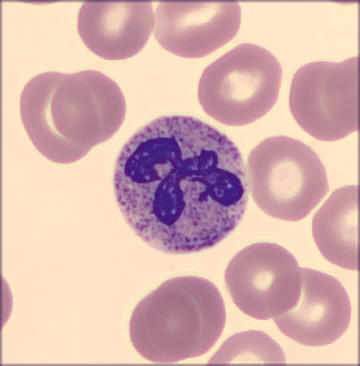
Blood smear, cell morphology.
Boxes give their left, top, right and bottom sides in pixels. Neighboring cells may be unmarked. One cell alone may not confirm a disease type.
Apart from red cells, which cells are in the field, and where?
Neutrophil: left=110, top=113, right=249, bottom=257